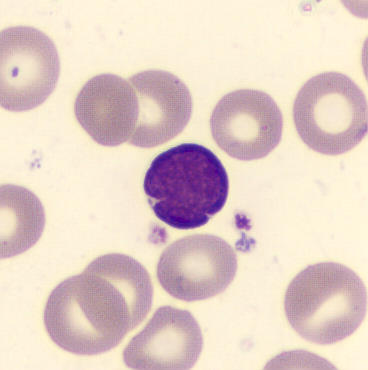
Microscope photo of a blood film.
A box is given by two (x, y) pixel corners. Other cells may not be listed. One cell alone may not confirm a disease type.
(143, 141)-(229, 229): follicular lymphoma cell